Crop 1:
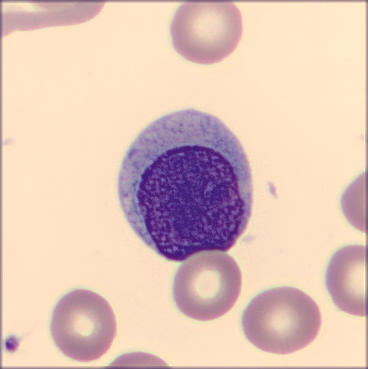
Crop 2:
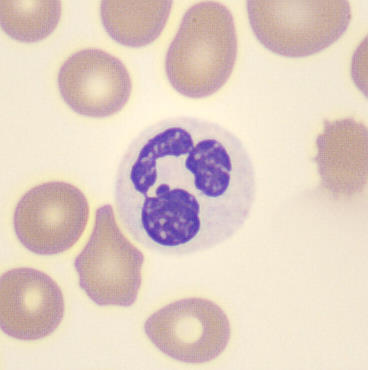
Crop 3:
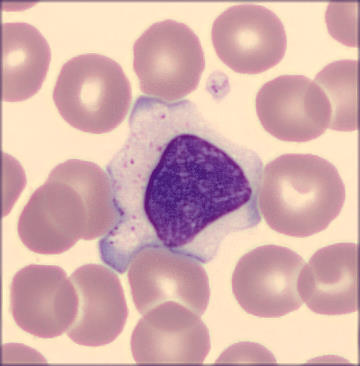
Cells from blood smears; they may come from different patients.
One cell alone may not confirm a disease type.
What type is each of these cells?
Crop 1: lymphocyte
Crop 2: neutrophil
Crop 3: large granular lymphocyte